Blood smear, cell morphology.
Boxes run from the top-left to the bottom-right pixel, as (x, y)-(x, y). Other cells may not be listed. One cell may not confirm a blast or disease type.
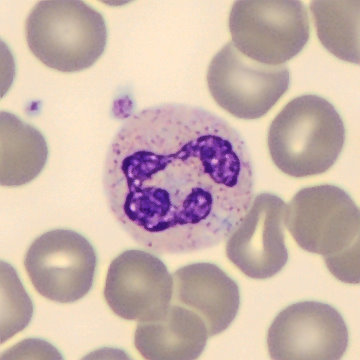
Neutrophil: (101, 101)-(255, 254)